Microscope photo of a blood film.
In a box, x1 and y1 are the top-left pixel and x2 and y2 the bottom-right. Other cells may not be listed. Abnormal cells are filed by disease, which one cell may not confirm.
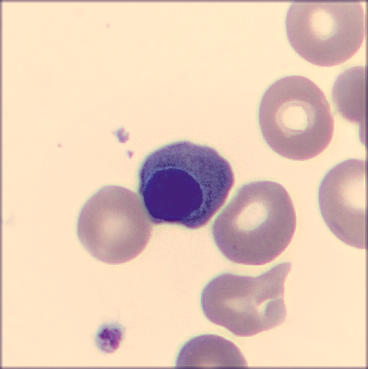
x1=136 y1=140 x2=235 y2=228: erythroblast